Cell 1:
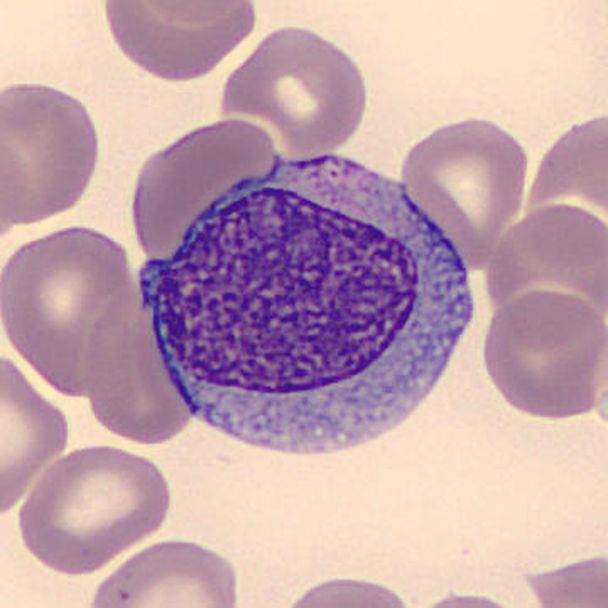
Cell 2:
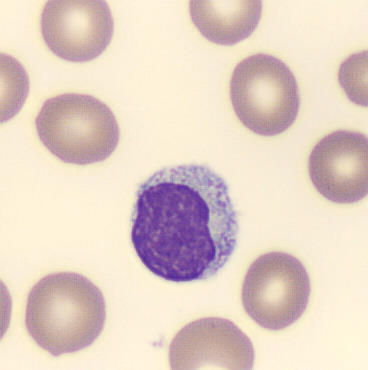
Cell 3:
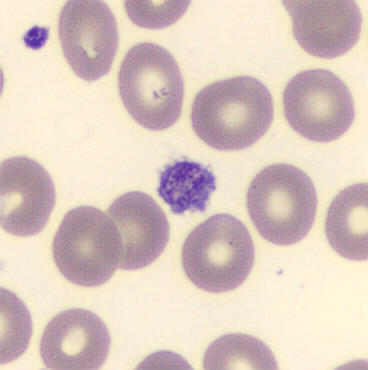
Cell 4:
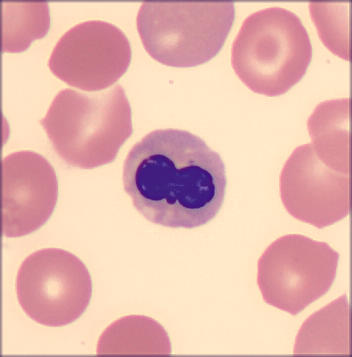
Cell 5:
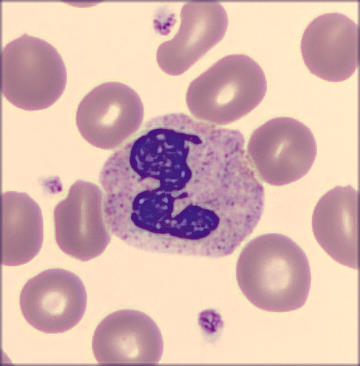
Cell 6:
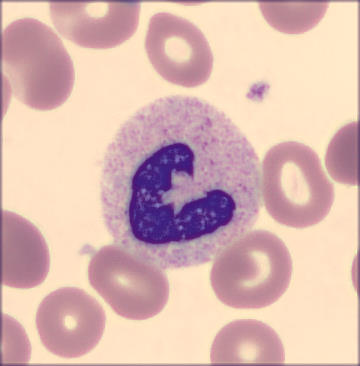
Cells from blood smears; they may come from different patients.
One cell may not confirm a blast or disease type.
Cell 1: monoblast
Cell 2: large granular lymphocyte
Cell 3: giant platelet
Cell 4: erythroblast
Cell 5: neutrophil
Cell 6: neutrophil